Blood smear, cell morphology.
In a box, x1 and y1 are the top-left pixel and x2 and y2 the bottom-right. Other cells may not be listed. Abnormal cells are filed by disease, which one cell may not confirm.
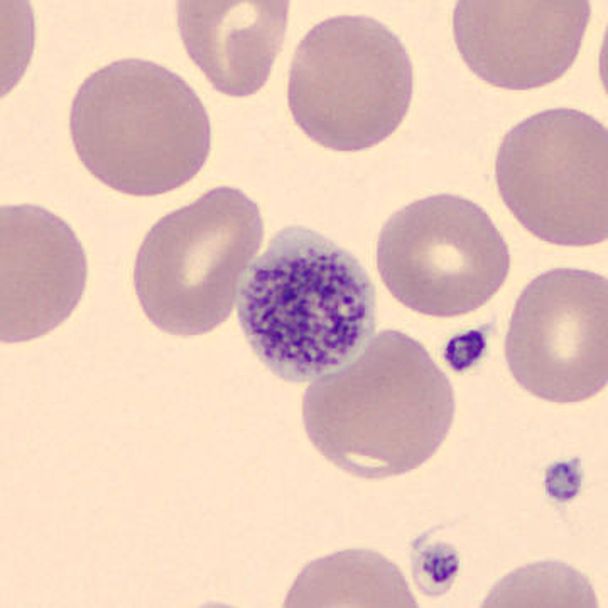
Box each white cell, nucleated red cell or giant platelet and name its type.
Giant platelet: x1=237 y1=230 x2=374 y2=382